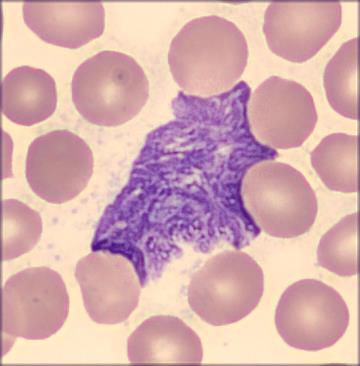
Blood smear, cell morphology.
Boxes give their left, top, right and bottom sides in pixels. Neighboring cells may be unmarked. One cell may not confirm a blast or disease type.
Lysed cell: left=92, top=86, right=272, bottom=286